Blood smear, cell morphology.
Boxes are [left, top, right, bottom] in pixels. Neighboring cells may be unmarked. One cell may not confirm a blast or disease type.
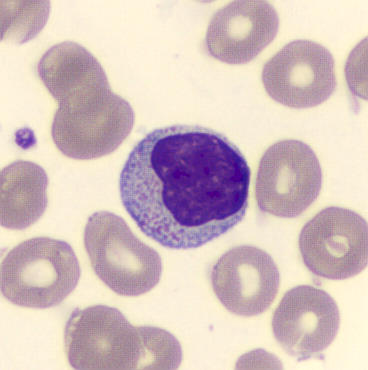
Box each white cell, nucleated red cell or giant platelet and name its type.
Large granular lymphocyte: [116, 121, 254, 251]